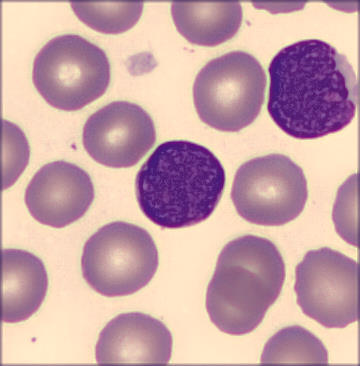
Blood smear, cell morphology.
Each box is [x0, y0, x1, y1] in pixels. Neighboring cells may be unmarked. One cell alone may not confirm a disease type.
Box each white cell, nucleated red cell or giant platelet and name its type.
Follicular lymphoma cell: [134, 137, 226, 229]
Follicular lymphoma cell: [265, 36, 355, 139]